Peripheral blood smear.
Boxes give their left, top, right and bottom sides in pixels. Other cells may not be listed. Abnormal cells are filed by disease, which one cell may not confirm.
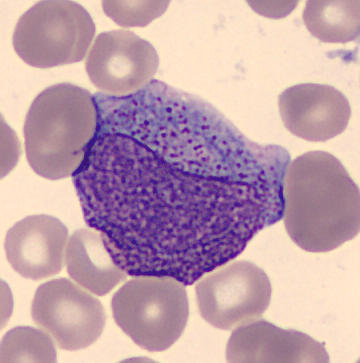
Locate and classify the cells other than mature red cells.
Promyelocyte: left=68, top=77, right=287, bottom=285